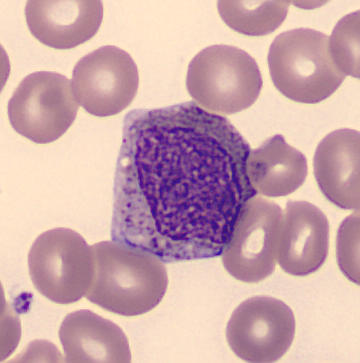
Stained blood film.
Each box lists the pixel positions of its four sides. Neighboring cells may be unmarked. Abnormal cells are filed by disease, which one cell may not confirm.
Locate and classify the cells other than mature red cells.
Myelocyte: left=110, top=101, right=256, bottom=263